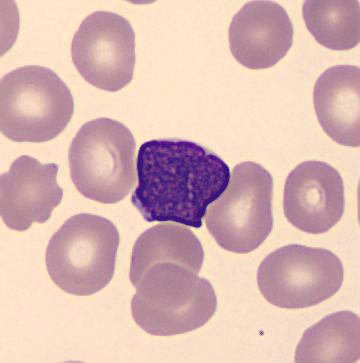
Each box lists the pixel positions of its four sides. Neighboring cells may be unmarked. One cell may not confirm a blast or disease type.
Blood smear, cell morphology.
Follicular lymphoma cell: left=129, top=135, right=230, bottom=226